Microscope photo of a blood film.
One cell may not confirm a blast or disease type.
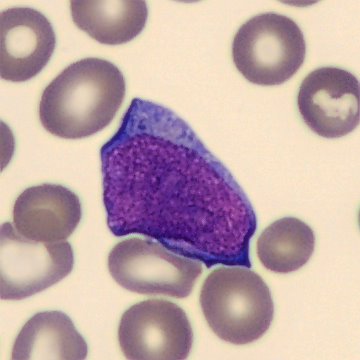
Myeloblast.